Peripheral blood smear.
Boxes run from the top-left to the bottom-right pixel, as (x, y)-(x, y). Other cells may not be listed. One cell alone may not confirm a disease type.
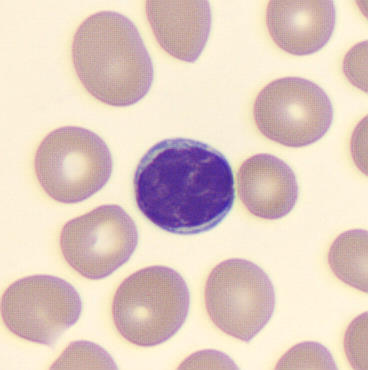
Chronic lymphocytic leukemia cell: (132, 134)-(237, 237)